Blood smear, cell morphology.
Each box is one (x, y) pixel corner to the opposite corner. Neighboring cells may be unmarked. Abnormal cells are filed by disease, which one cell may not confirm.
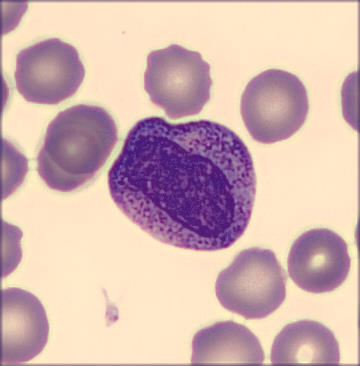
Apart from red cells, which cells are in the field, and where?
Myelocyte: (106, 115) to (259, 254)